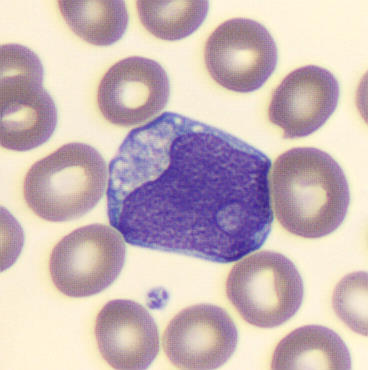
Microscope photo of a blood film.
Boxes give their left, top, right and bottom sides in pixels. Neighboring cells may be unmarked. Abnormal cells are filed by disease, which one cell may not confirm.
left=101, top=106, right=279, bottom=265: myeloblast